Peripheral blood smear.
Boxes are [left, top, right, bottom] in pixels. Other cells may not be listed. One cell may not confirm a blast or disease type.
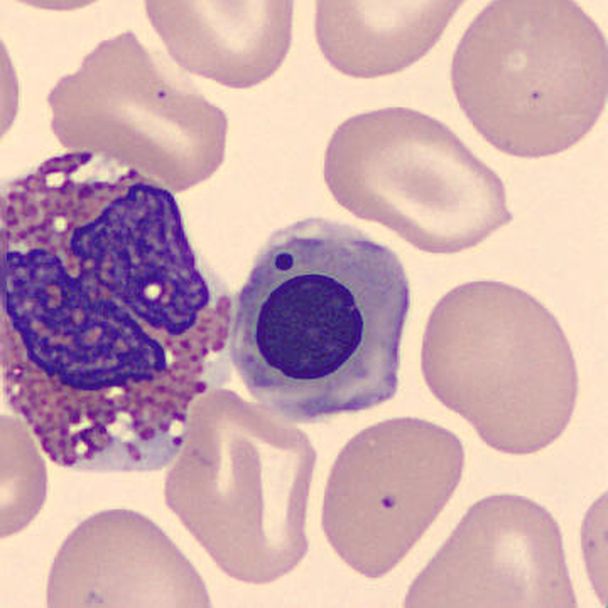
Erythroblast: [230, 214, 411, 425]